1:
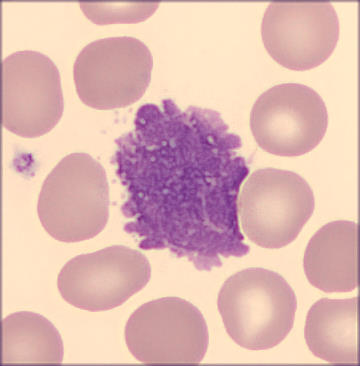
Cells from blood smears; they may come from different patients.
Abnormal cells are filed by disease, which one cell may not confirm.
Lysed cell.
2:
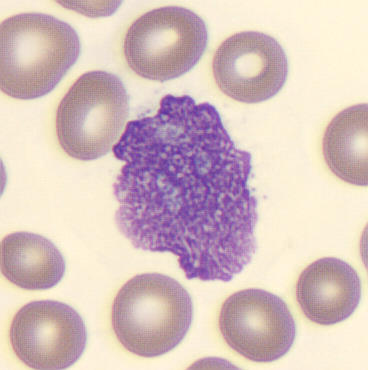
Lysed cell.